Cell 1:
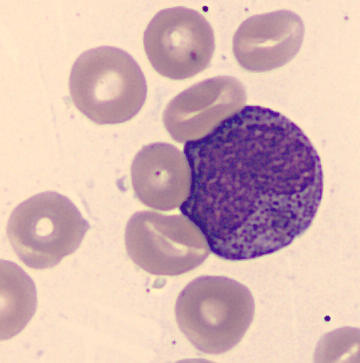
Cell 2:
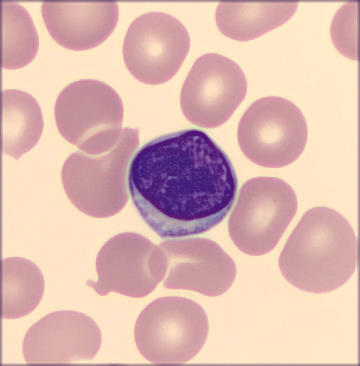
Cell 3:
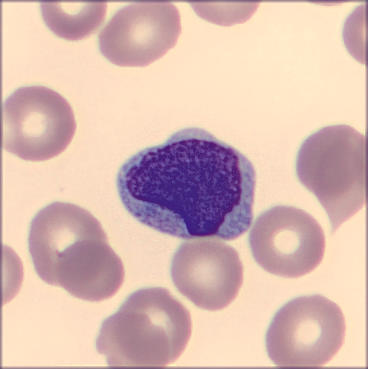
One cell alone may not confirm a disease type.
Cells from blood smears; they may come from different patients.
Cell 1: myelocyte
Cell 2: lymphocyte
Cell 3: lymphocyte